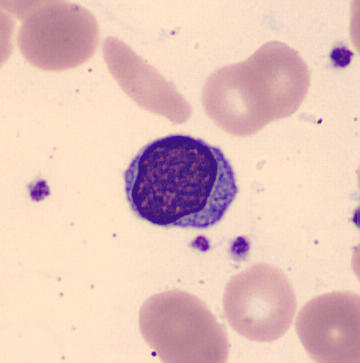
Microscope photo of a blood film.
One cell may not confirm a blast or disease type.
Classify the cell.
Marginal zone lymphoma cell.